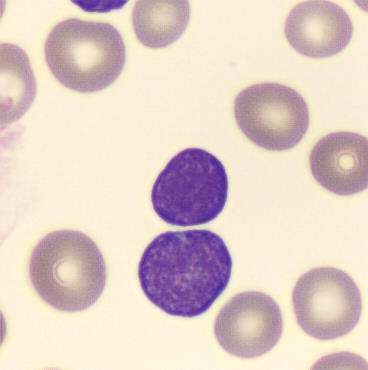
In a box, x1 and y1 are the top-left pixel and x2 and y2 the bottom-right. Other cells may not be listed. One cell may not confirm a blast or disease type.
Microscope photo of a blood film.
Follicular lymphoma cell: x1=136 y1=228 x2=234 y2=316
Follicular lymphoma cell: x1=147 y1=145 x2=232 y2=226